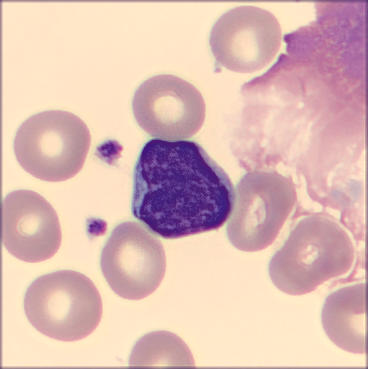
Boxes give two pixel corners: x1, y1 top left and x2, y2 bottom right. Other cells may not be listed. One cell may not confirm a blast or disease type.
Microscope photo of a blood film.
Chronic lymphocytic leukemia cell: x1=129 y1=136 x2=233 y2=240